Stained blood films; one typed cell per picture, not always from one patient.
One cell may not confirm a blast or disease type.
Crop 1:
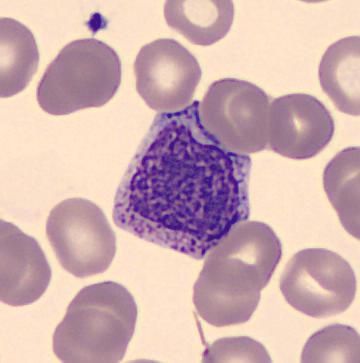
Myelocyte.
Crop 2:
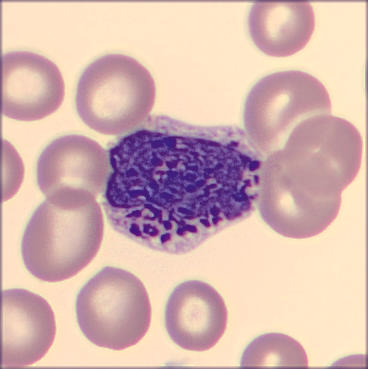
Basophil.
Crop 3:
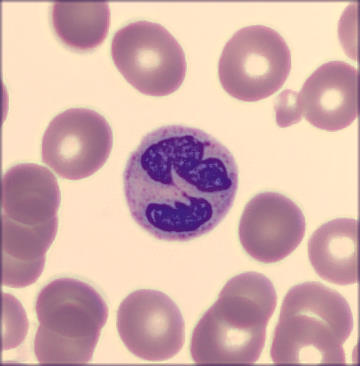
Neutrophil.
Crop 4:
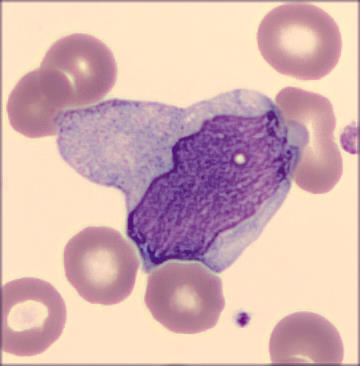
Monocyte.